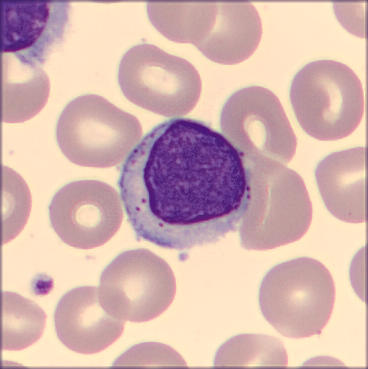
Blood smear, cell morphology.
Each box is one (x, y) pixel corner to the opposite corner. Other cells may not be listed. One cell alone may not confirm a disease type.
(119, 116) to (254, 250): chronic lymphocytic leukemia cell